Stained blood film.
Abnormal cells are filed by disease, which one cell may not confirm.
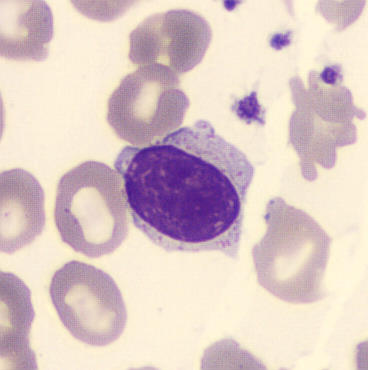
Large granular lymphocyte.